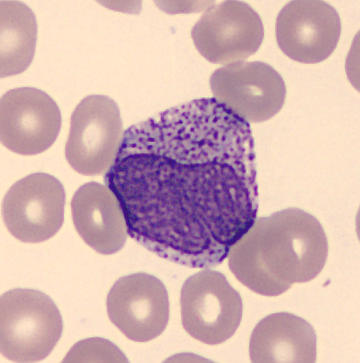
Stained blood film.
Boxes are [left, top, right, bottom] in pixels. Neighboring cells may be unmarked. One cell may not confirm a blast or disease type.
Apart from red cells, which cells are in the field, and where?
Metamyelocyte or myelocyte (labeled differently on repeated readings): [104, 98, 260, 269]